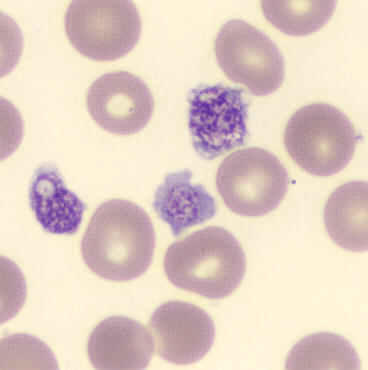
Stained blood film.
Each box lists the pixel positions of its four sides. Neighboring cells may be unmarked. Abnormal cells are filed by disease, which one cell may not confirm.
Giant platelet: left=26, top=164, right=85, bottom=236
Giant platelet: left=183, top=83, right=250, bottom=160